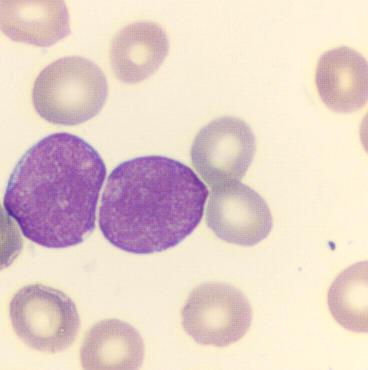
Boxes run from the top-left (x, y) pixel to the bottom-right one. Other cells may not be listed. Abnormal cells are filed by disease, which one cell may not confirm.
Blood smear, cell morphology.
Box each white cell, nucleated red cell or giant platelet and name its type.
Lymphoblast: (4, 130) to (108, 250)
Lymphoblast: (97, 152) to (209, 257)